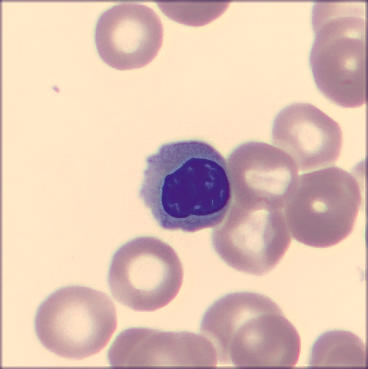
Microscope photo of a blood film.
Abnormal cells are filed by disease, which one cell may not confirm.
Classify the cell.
Erythroblast.